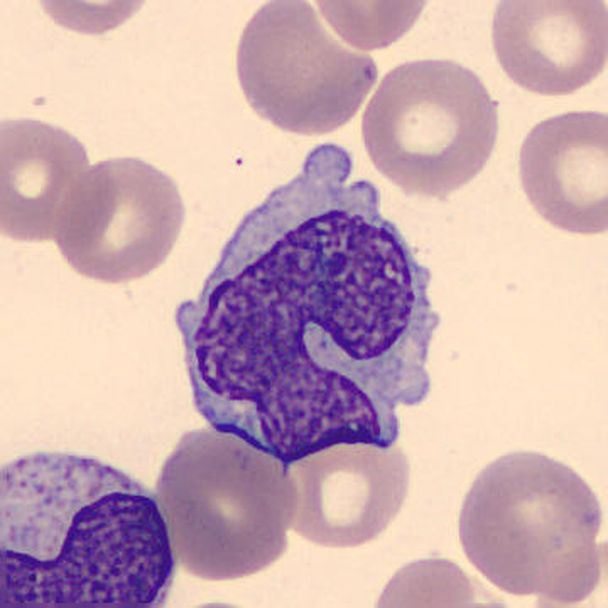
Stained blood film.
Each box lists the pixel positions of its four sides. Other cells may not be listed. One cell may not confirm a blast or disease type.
left=175, top=142, right=437, bottom=496: monoblast